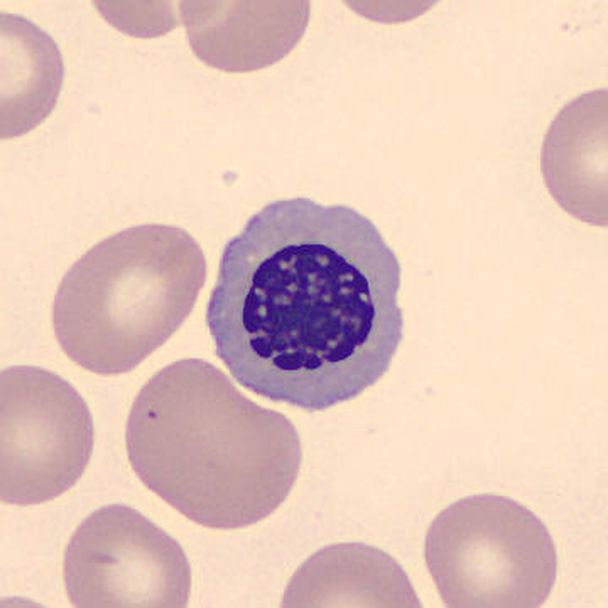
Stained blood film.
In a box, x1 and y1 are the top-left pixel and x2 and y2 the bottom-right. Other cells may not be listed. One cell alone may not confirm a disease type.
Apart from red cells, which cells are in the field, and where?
Erythroblast: x1=208 y1=197 x2=405 y2=412